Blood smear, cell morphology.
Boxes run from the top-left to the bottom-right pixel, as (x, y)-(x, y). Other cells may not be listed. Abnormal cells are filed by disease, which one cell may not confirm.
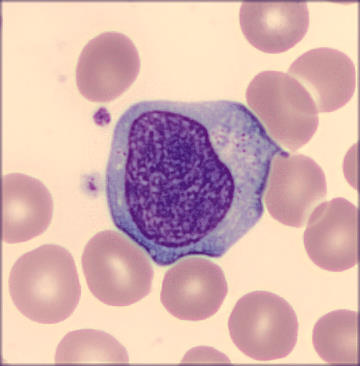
Hyperbasophilic/activated lymphocyte: (103, 97)-(276, 267)